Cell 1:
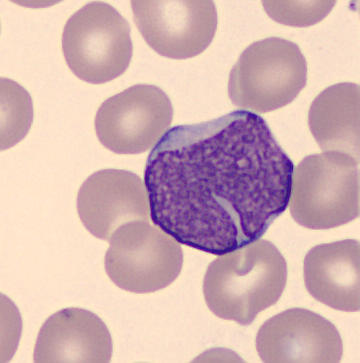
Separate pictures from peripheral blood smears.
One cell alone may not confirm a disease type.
Mantle cell lymphoma cell.
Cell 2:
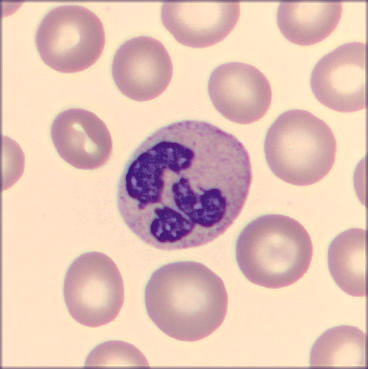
Neutrophil.
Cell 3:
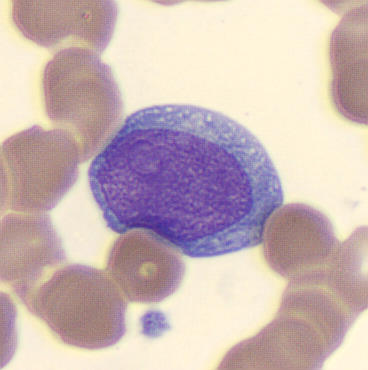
Monoblast.
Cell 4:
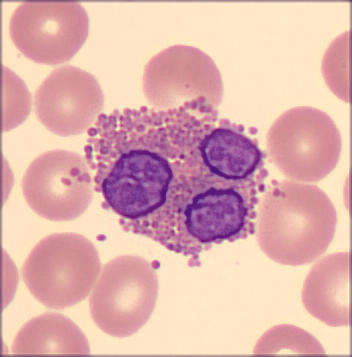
Eosinophil.
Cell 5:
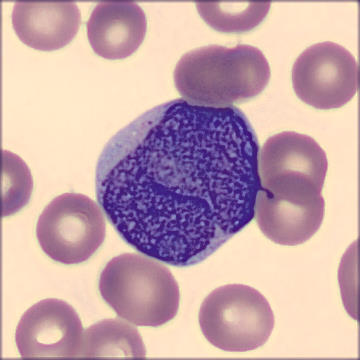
Acute promyelocytic leukemia (AML-M3) cell.
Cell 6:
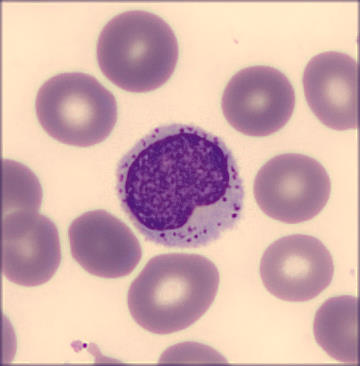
Large granular lymphocyte.
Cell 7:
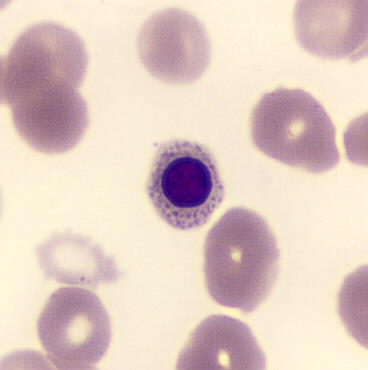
Erythroblast.
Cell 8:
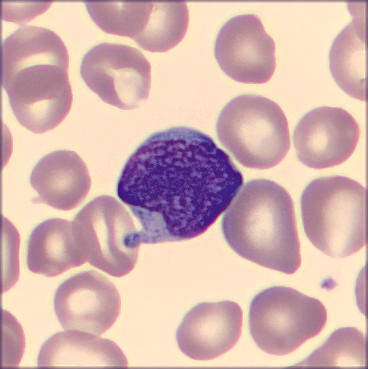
Lymphoblast.